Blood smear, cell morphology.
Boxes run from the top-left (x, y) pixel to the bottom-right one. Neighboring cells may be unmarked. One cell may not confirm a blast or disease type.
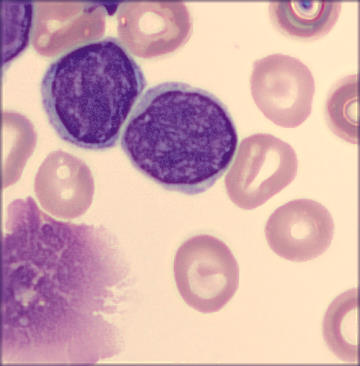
3 cells are marked: chronic lymphocytic leukemia cell (2) and lysed cell (1).
Lysed cell: (0, 192) to (125, 366)
Chronic lymphocytic leukemia cell: (38, 38) to (145, 151)
Chronic lymphocytic leukemia cell: (123, 79) to (237, 196)